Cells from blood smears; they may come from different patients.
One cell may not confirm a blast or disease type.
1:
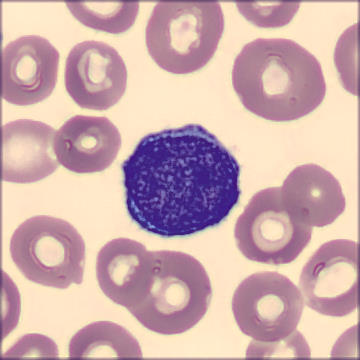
Mantle cell lymphoma cell.
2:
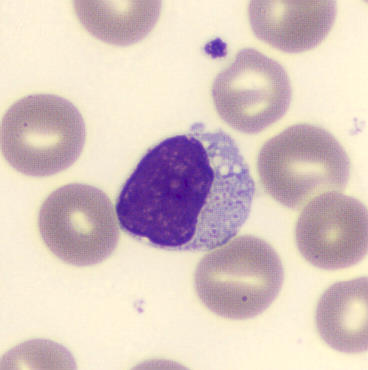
Large granular lymphocyte.
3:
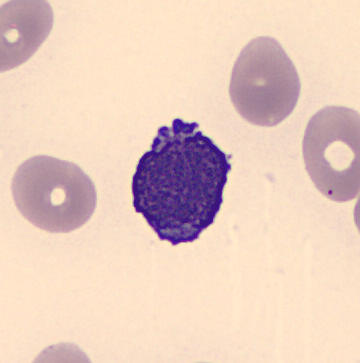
Acute promyelocytic leukemia (AML-M3) cell.
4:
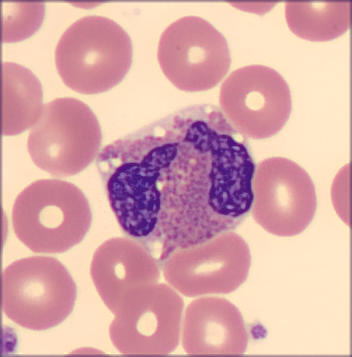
Eosinophil.